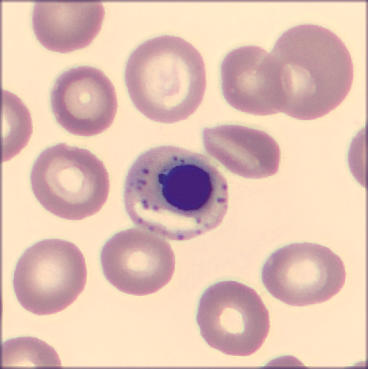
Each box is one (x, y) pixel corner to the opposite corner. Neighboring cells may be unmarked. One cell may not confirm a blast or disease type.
Stained blood film.
(123, 142) to (227, 241): erythroblast